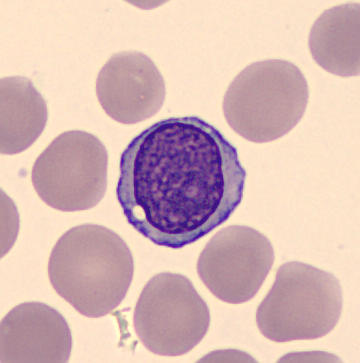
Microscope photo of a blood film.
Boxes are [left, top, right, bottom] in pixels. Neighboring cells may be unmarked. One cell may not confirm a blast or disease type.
[115, 114, 246, 251]: chronic lymphocytic leukemia cell